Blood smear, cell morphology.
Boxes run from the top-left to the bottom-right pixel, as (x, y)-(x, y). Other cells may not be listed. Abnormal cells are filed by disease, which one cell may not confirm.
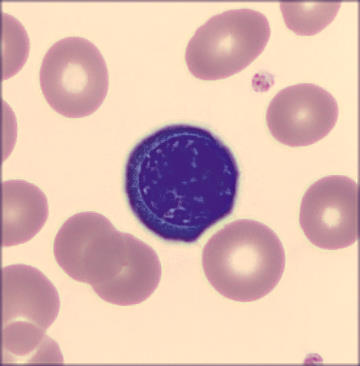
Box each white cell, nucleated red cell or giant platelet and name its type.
Erythroblast: (122, 121)-(240, 244)